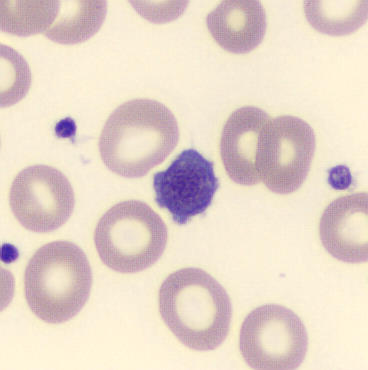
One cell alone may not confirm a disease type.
Microscope photo of a blood film.
Classified as a giant platelet.